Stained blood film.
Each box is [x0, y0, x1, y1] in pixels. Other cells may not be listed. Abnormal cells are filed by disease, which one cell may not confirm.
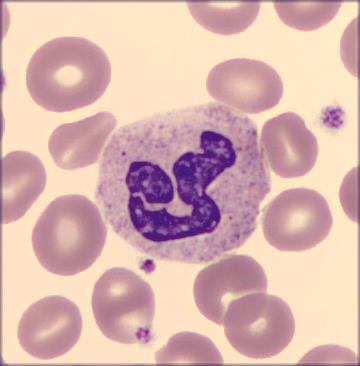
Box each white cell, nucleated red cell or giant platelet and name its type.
Neutrophil: [93, 102, 270, 267]